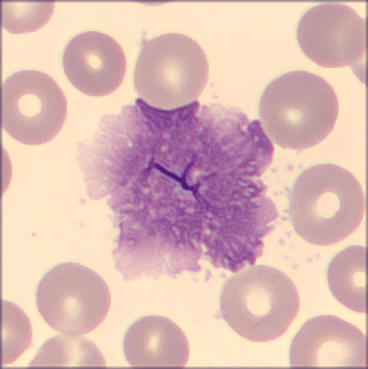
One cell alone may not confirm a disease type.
Blood smear, cell morphology.
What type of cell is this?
Lysed cell.